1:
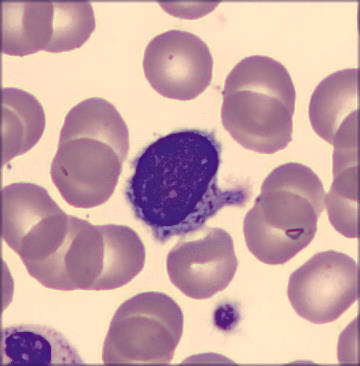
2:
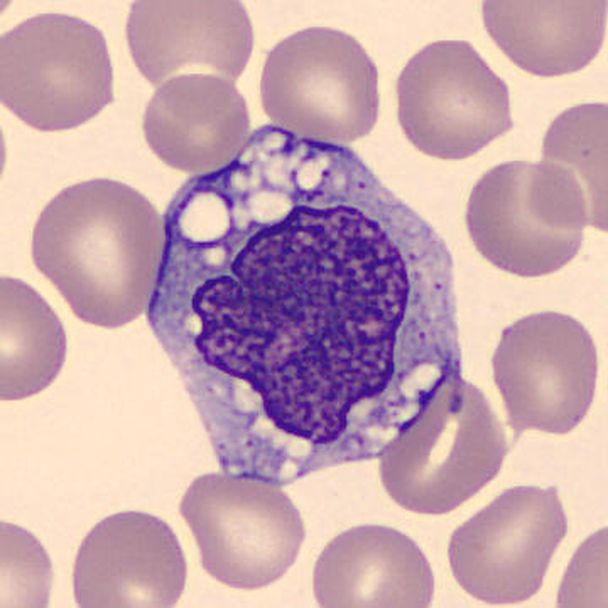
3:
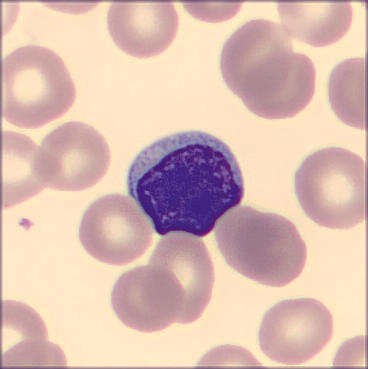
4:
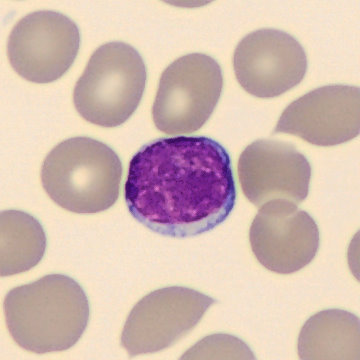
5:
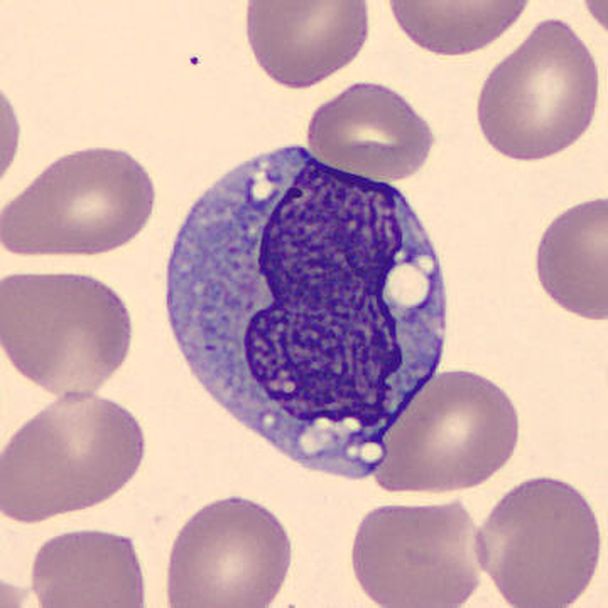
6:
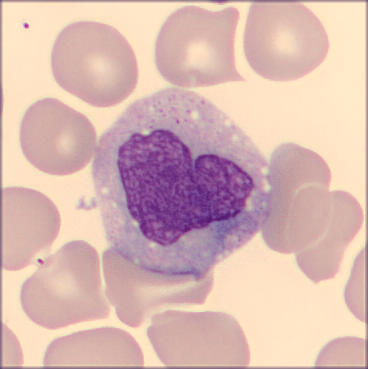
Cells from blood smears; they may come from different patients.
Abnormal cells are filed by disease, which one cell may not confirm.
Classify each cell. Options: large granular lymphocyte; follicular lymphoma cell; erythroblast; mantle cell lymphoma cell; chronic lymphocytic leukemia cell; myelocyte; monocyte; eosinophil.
1: large granular lymphocyte
2: monocyte
3: chronic lymphocytic leukemia cell
4: chronic lymphocytic leukemia cell
5: monocyte
6: monocyte